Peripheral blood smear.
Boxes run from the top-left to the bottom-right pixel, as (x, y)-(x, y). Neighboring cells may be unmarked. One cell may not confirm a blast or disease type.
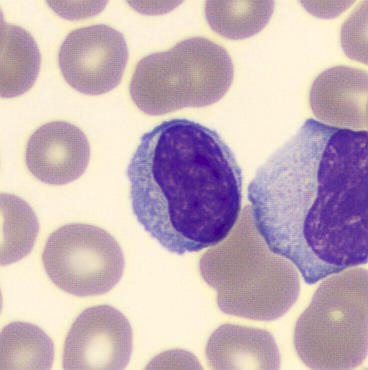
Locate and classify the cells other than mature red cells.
Hyperbasophilic/activated lymphocyte: (124, 117)-(244, 255)
Hyperbasophilic/activated lymphocyte: (243, 101)-(359, 292)